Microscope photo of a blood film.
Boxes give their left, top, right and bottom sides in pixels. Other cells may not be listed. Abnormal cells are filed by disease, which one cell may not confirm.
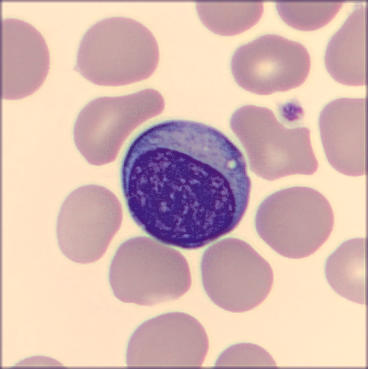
Hyperbasophilic/activated lymphocyte: left=119, top=116, right=252, bottom=251